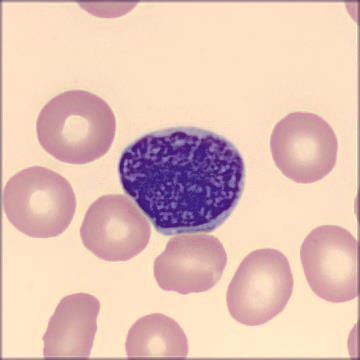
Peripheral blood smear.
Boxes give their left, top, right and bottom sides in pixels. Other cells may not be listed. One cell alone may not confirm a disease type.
left=118, top=122, right=247, bottom=235: undifferentiated blast